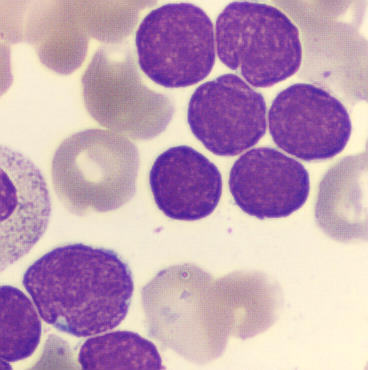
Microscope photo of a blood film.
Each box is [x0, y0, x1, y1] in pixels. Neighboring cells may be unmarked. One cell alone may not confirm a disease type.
6 cells are marked: follicular lymphoma cell (6).
Follicular lymphoma cell: [24, 239, 134, 336]
Follicular lymphoma cell: [112, 3, 223, 80]
Follicular lymphoma cell: [147, 143, 223, 221]
Follicular lymphoma cell: [209, 3, 325, 83]
Follicular lymphoma cell: [225, 146, 312, 219]
Follicular lymphoma cell: [257, 80, 354, 157]